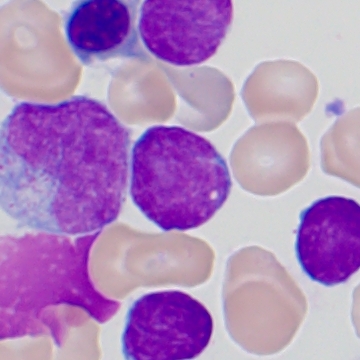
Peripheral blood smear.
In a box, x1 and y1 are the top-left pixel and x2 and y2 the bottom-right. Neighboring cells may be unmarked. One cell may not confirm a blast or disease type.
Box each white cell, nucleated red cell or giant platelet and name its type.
6 cells are marked: follicular lymphoma cell (3), large granular lymphocyte (1), lysed cell (1) and erythroblast (1).
Large granular lymphocyte: x1=0 y1=90 x2=127 y2=232
Lysed cell: x1=1 y1=237 x2=89 y2=318
Erythroblast: x1=56 y1=0 x2=134 y2=64
Follicular lymphoma cell: x1=117 y1=270 x2=212 y2=353
Follicular lymphoma cell: x1=128 y1=122 x2=233 y2=232
Follicular lymphoma cell: x1=281 y1=171 x2=360 y2=289